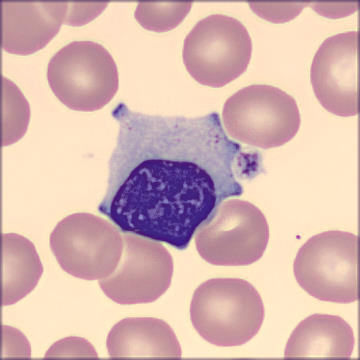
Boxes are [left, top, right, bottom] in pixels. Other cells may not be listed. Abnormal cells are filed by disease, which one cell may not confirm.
Stained blood film.
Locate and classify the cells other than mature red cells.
Large granular lymphocyte: [98, 108, 242, 252]